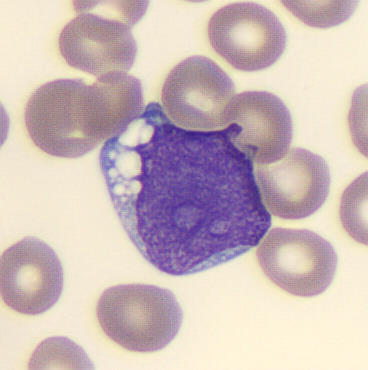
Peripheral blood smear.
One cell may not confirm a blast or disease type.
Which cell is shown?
Myeloblast.